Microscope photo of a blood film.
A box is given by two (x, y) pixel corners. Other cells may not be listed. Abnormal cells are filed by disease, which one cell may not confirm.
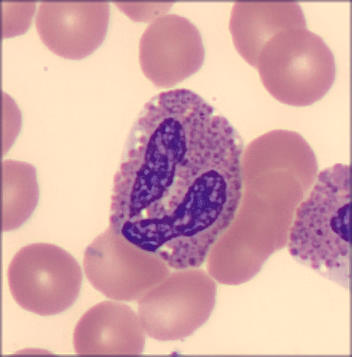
(109, 86)-(244, 272): eosinophil
(288, 163)-(352, 291): eosinophil